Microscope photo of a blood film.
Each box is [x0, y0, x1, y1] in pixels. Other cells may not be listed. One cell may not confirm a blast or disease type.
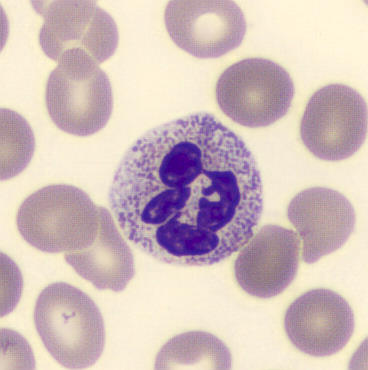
Neutrophil: [107, 110, 266, 269]